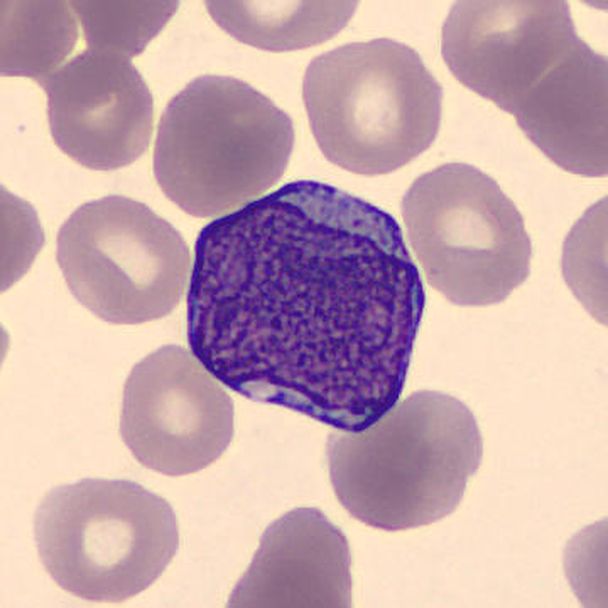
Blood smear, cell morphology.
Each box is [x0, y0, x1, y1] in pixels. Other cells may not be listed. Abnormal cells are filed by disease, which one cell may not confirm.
Myeloblast: [187, 176, 426, 428]